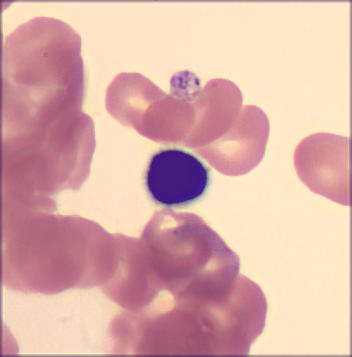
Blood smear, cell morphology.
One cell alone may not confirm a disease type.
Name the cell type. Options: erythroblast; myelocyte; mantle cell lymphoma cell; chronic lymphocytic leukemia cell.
The cell is an erythroblast.